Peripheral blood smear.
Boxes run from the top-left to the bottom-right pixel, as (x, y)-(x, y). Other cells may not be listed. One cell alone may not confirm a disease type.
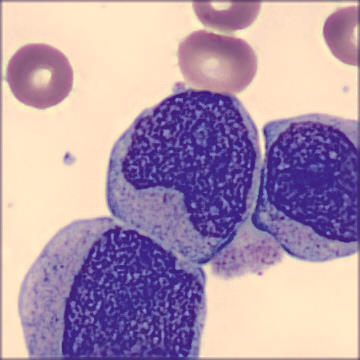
3 cells are marked: acute promyelocytic leukemia (AML-M3) cell (3).
(31, 220)-(228, 360): acute promyelocytic leukemia (AML-M3) cell
(106, 85)-(277, 281): acute promyelocytic leukemia (AML-M3) cell
(263, 118)-(358, 277): acute promyelocytic leukemia (AML-M3) cell